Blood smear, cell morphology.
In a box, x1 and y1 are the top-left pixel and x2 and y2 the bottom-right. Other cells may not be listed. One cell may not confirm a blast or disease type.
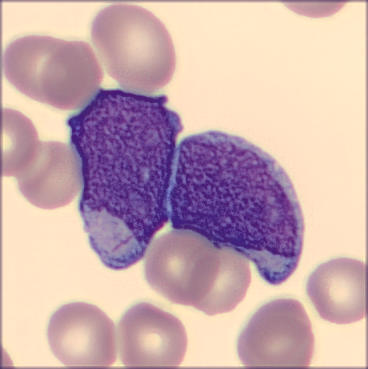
Myeloblast: x1=67 y1=86 x2=181 y2=271
Myeloblast: x1=166 y1=129 x2=305 y2=284